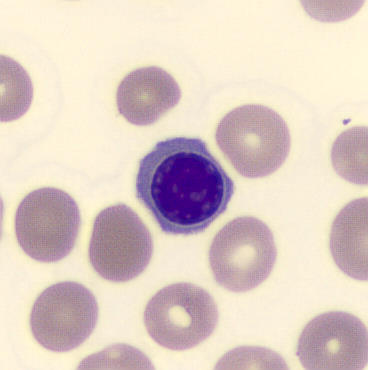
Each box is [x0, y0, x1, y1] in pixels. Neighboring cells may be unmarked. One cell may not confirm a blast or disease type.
Microscope photo of a blood film.
Erythroblast: [134, 134, 233, 236]